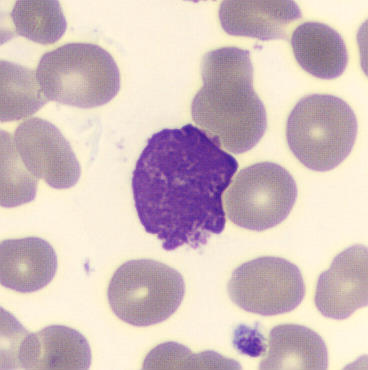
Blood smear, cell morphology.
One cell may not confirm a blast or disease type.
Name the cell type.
Lysed cell.